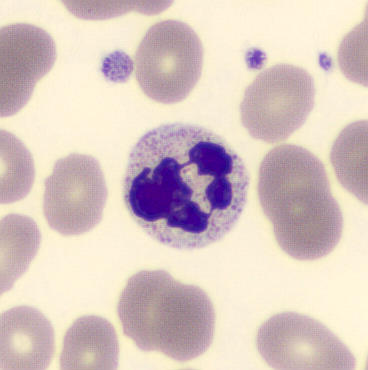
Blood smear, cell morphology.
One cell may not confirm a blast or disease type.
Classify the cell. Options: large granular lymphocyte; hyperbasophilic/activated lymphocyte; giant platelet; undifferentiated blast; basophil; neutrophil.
Neutrophil.